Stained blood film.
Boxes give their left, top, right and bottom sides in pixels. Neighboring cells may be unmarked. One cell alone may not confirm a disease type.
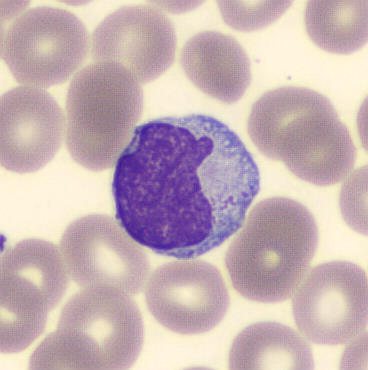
left=109, top=112, right=260, bottom=259: hyperbasophilic/activated lymphocyte